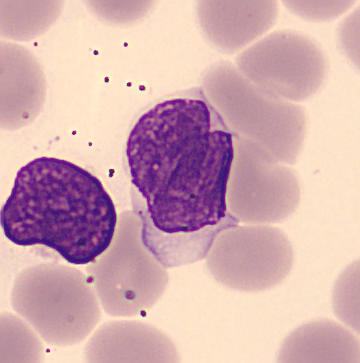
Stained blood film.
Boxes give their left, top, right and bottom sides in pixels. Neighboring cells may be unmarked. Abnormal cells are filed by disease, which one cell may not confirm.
Sézary cell: left=122, top=87, right=237, bottom=264